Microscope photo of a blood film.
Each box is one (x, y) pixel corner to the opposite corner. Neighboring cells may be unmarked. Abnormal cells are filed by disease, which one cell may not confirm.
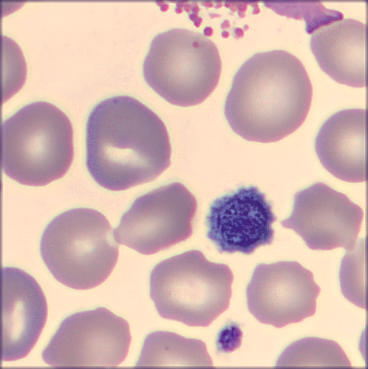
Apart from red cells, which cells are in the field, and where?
Giant platelet: (202, 182) to (275, 255)